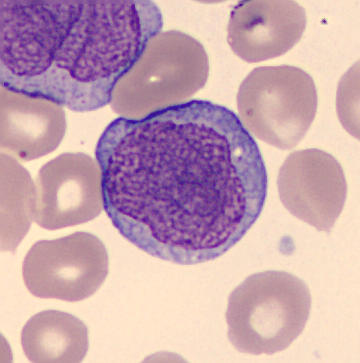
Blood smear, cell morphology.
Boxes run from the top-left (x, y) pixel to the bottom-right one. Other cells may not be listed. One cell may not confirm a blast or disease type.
(93, 97) to (270, 267): monoblast